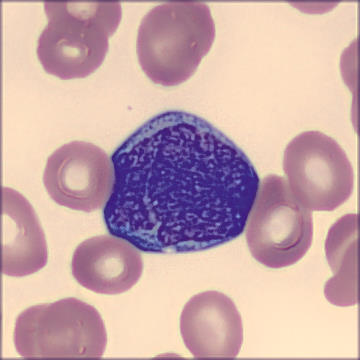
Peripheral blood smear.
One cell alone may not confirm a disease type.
Undifferentiated blast.